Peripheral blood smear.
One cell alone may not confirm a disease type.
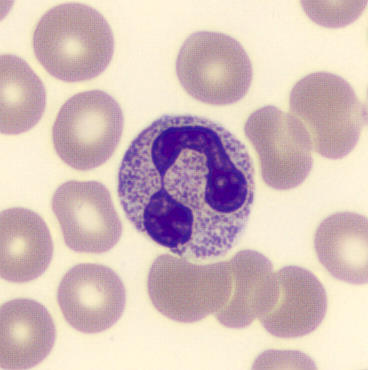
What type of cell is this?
The cell is a neutrophil.